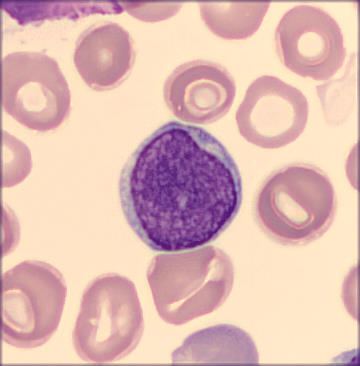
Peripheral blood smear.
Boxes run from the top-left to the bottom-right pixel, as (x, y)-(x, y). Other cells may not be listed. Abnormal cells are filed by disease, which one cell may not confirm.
Chronic lymphocytic leukemia cell: (118, 120)-(243, 254)
Chronic lymphocytic leukemia cell: (318, 344)-(357, 365)